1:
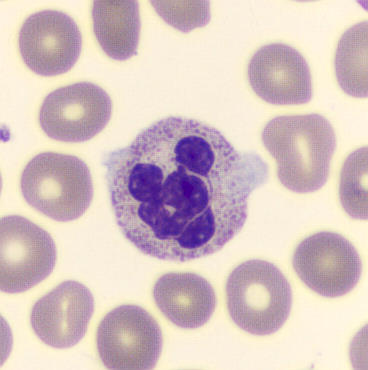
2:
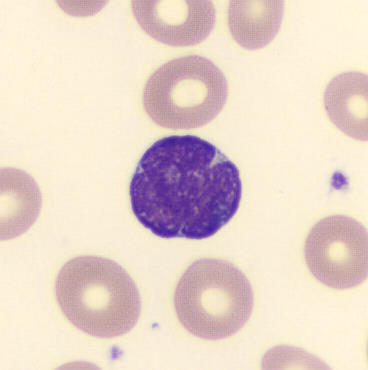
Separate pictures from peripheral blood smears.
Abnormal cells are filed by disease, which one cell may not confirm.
1: neutrophil
2: mantle cell lymphoma cell